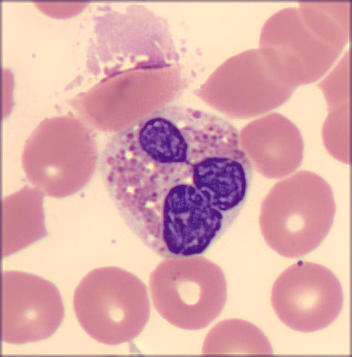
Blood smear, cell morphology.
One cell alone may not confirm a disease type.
Eosinophil.